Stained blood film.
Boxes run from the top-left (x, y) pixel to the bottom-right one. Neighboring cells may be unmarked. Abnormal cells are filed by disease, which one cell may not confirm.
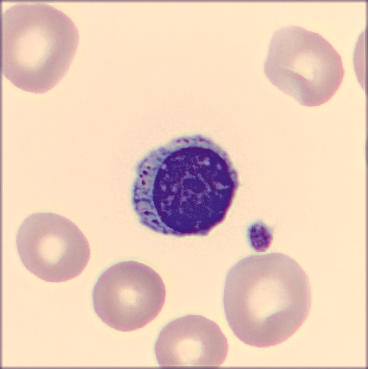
Large granular lymphocyte: (129, 132) to (239, 238)